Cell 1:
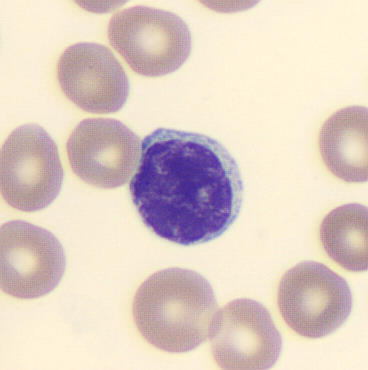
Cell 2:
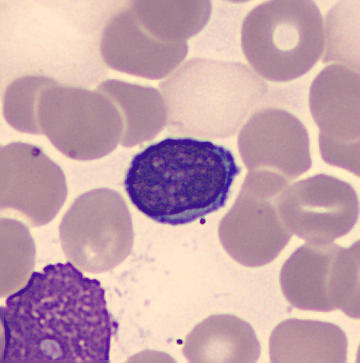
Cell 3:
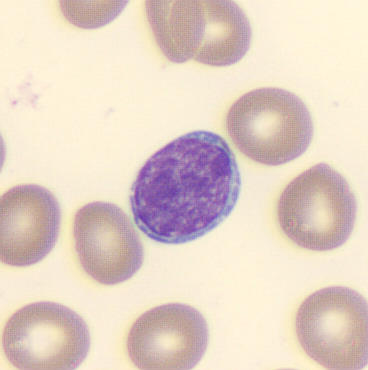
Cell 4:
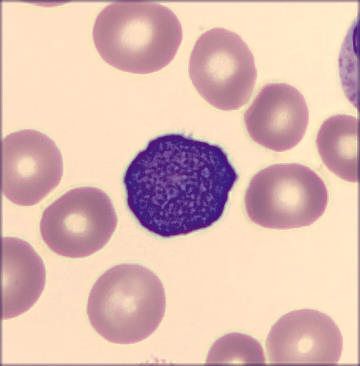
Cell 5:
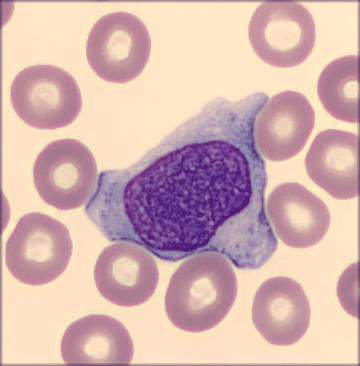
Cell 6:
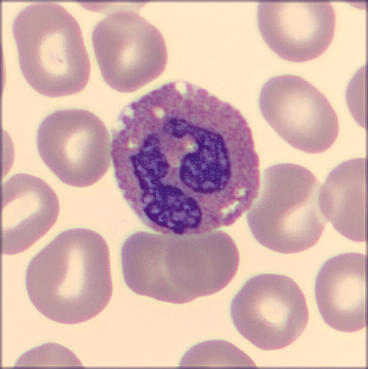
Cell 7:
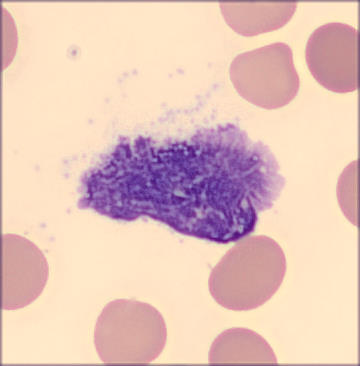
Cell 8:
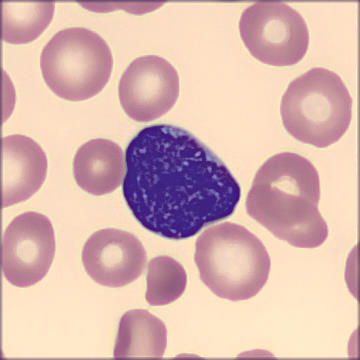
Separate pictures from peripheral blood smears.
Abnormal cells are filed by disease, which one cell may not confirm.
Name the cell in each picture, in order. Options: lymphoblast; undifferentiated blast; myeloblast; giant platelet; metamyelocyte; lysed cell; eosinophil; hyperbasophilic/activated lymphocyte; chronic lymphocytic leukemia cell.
Cell 1: chronic lymphocytic leukemia cell
Cell 2: chronic lymphocytic leukemia cell
Cell 3: chronic lymphocytic leukemia cell
Cell 4: lymphoblast
Cell 5: hyperbasophilic/activated lymphocyte
Cell 6: eosinophil
Cell 7: lysed cell
Cell 8: undifferentiated blast